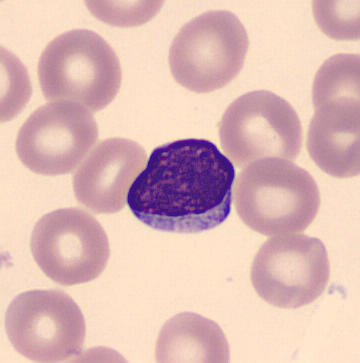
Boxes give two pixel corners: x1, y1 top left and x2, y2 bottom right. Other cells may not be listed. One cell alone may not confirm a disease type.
Microscope photo of a blood film.
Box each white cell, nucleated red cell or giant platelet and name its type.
Chronic lymphocytic leukemia cell: x1=127 y1=135 x2=236 y2=235